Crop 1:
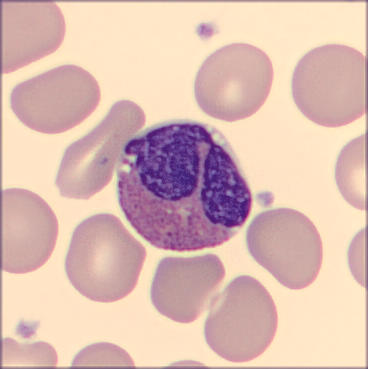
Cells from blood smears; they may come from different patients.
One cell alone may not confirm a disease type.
Eosinophil.
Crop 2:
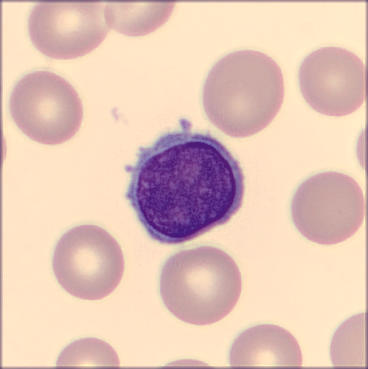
Chronic lymphocytic leukemia cell.
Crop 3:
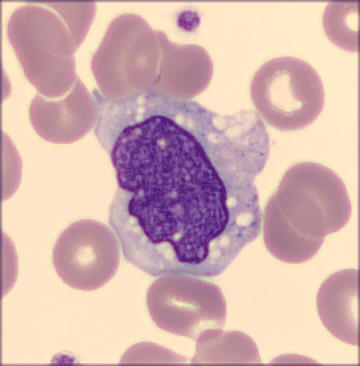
Monocyte.